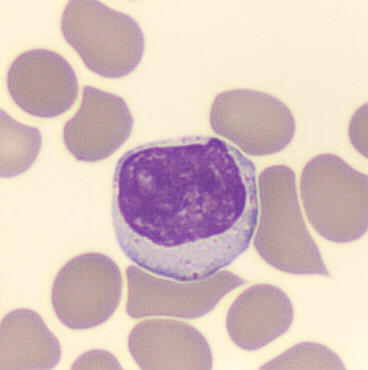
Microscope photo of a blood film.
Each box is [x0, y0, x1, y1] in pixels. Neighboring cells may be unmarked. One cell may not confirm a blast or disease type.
Large granular lymphocyte: [109, 133, 261, 284]